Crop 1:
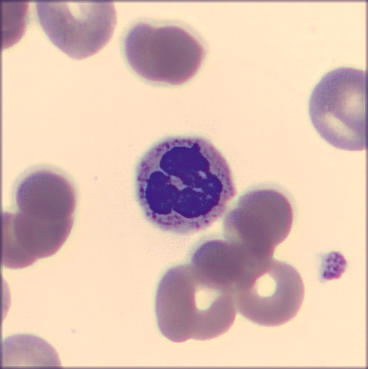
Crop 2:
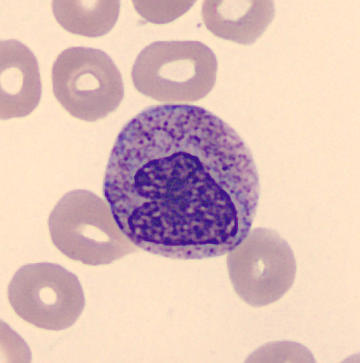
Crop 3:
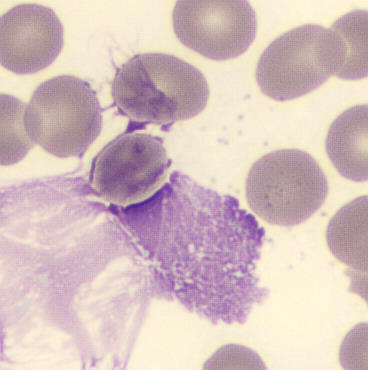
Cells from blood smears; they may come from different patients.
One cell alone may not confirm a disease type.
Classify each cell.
Crop 1: neutrophil
Crop 2: metamyelocyte
Crop 3: lysed cell